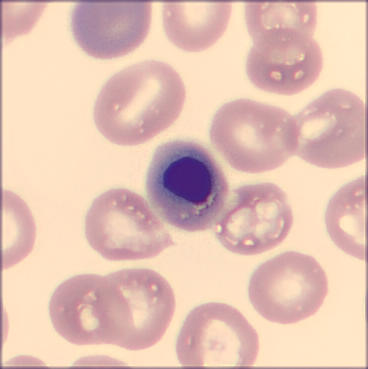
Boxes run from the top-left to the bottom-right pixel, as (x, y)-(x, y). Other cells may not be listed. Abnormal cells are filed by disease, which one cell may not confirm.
Microscope photo of a blood film.
(144, 138)-(229, 231): erythroblast